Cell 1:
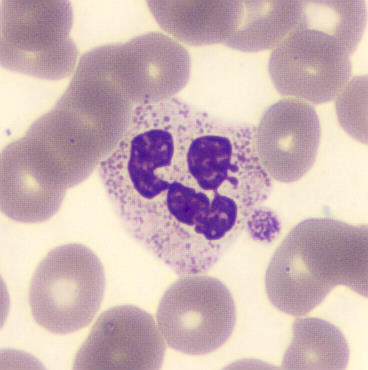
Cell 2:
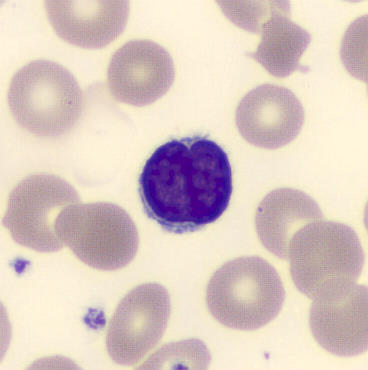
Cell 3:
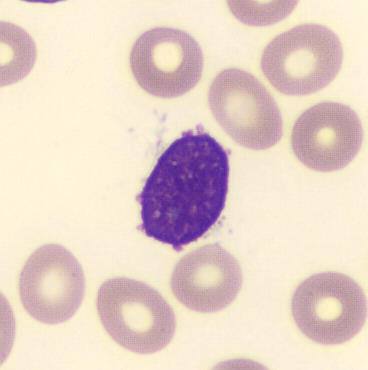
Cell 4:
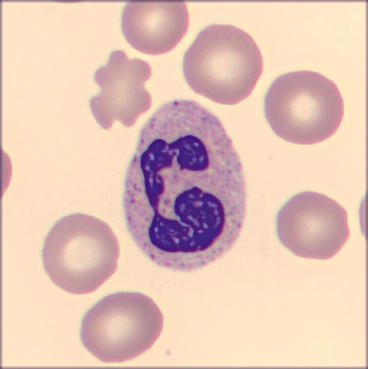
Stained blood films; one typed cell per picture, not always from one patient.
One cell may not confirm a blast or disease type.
Cell 1: neutrophil
Cell 2: chronic lymphocytic leukemia cell
Cell 3: lymphocyte
Cell 4: neutrophil